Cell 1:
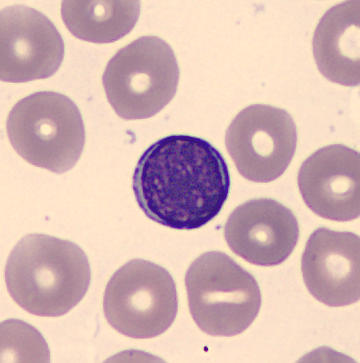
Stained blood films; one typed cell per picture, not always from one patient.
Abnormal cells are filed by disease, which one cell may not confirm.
Chronic lymphocytic leukemia cell.
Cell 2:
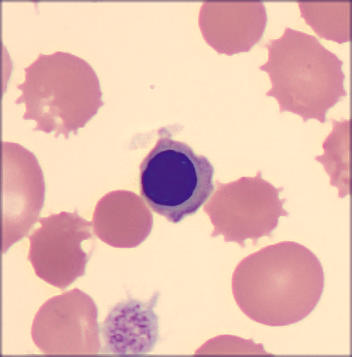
Erythroblast.
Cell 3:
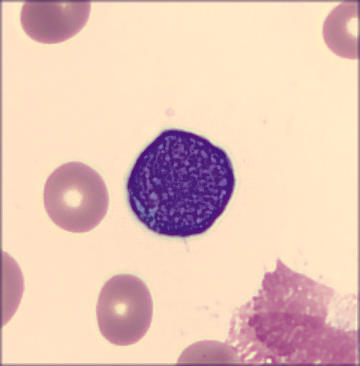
Lymphoblast.
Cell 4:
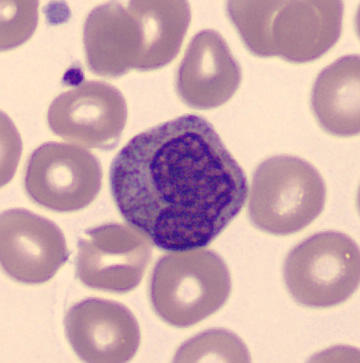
Metamyelocyte.
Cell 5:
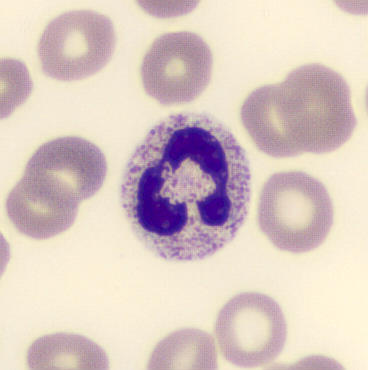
Neutrophil.
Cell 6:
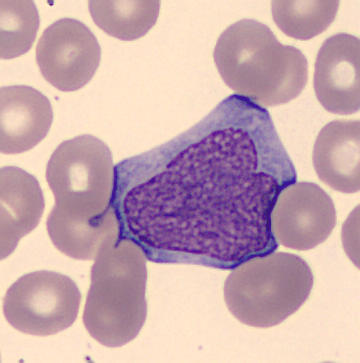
Hyperbasophilic/activated lymphocyte.